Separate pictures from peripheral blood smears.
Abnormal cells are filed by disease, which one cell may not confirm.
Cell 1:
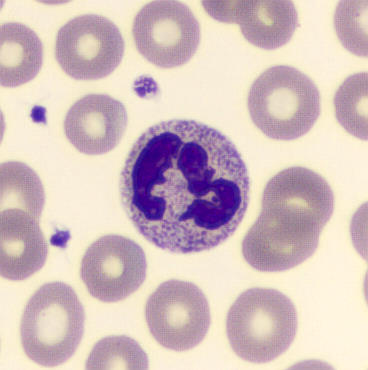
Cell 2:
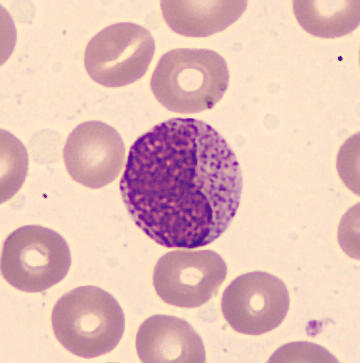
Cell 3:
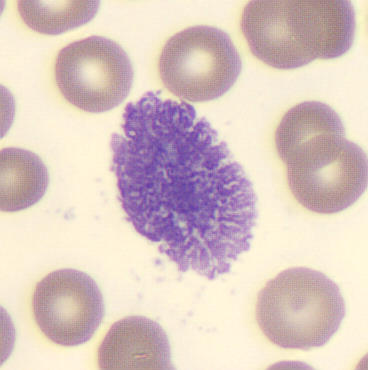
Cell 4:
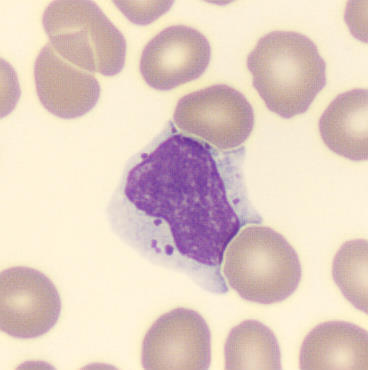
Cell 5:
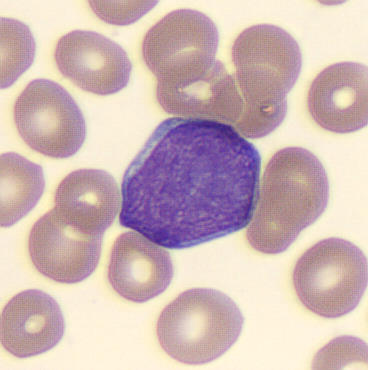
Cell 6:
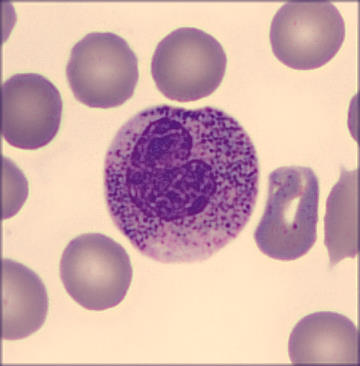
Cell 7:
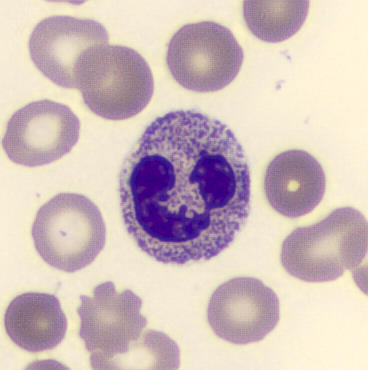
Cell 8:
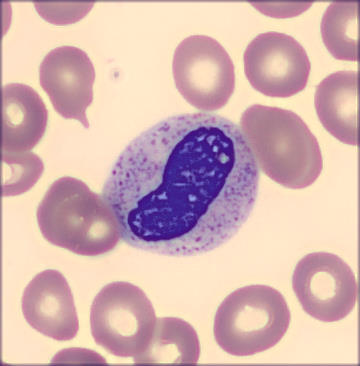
Cell 1: neutrophil
Cell 2: metamyelocyte
Cell 3: lysed cell
Cell 4: large granular lymphocyte
Cell 5: myeloblast
Cell 6: metamyelocyte
Cell 7: neutrophil
Cell 8: metamyelocyte